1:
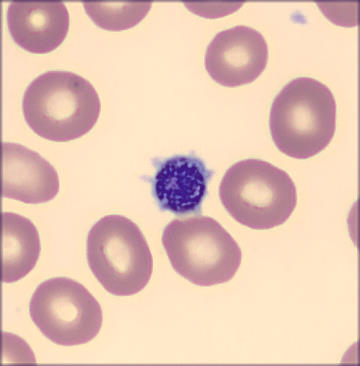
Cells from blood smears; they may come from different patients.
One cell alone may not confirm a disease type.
Giant platelet.
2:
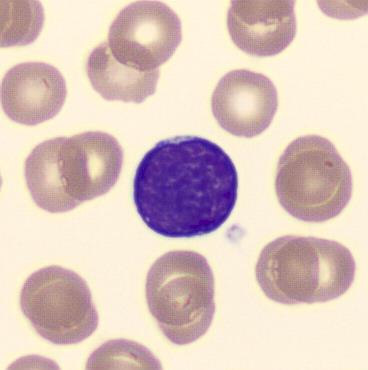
Lymphocyte.